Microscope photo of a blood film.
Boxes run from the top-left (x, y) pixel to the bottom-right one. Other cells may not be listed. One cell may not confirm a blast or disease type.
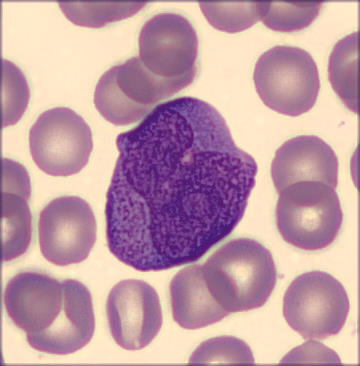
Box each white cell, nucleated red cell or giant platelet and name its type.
Acute promyelocytic leukemia (AML-M3) cell: (100, 97) to (256, 273)